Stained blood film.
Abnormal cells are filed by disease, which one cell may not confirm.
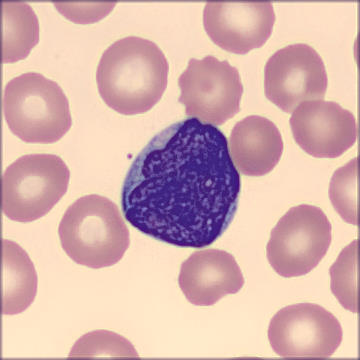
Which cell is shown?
Undifferentiated blast.